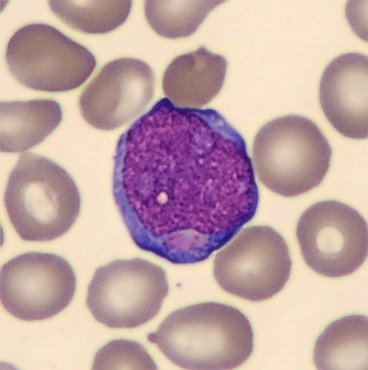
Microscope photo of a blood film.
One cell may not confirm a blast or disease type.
Myeloblast.